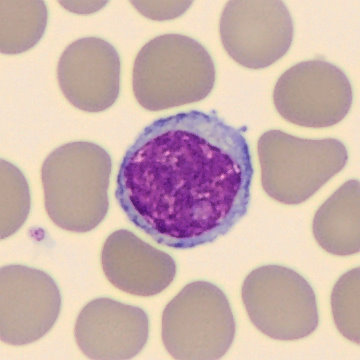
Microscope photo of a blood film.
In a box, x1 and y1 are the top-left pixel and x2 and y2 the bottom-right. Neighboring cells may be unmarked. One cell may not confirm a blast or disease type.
x1=112 y1=105 x2=257 y2=252: chronic lymphocytic leukemia cell